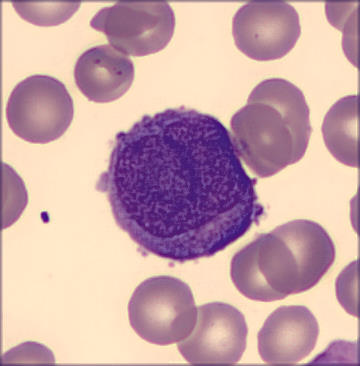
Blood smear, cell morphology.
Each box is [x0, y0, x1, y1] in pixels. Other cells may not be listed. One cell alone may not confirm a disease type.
Acute promyelocytic leukemia (AML-M3) cell: [97, 105, 258, 264]